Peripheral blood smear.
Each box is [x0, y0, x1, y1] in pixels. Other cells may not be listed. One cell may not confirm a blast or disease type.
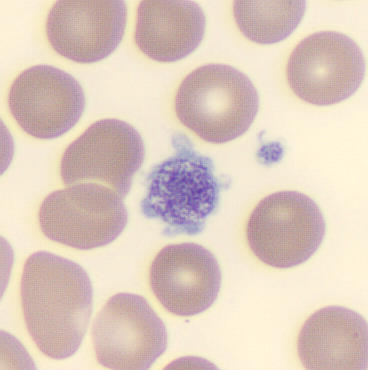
[139, 131, 224, 243]: giant platelet